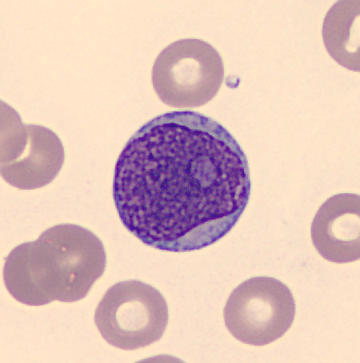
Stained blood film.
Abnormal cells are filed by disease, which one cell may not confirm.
Cell type: myeloblast.